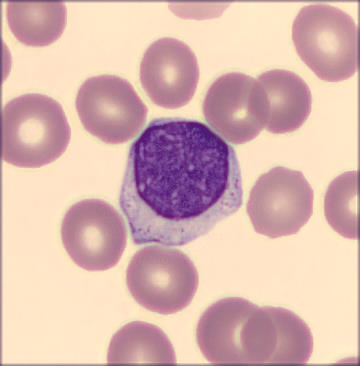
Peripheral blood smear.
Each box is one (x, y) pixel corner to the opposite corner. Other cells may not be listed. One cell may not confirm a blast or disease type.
Large granular lymphocyte: (118, 116) to (243, 245)